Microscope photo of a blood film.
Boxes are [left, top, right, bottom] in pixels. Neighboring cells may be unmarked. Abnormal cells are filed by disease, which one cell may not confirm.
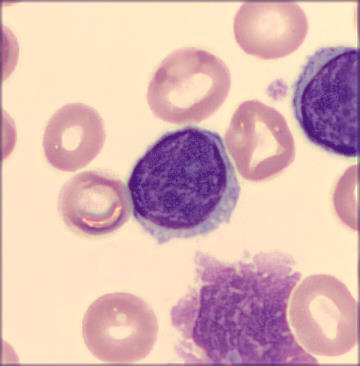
Chronic lymphocytic leukemia cell: [125, 124, 240, 244]
Lysed cell: [175, 260, 317, 366]
Chronic lymphocytic leukemia cell: [260, 24, 360, 152]
3 cells are marked: chronic lymphocytic leukemia cell (2) and lysed cell (1).